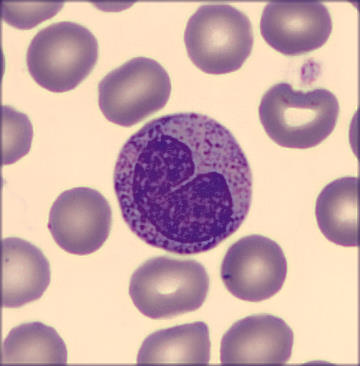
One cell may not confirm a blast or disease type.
Microscope photo of a blood film.
Metamyelocyte.